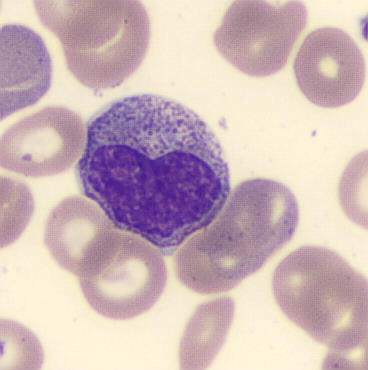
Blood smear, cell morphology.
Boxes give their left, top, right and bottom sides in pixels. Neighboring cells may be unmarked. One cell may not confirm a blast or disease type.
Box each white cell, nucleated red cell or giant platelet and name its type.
Metamyelocyte: left=75, top=91, right=234, bottom=252